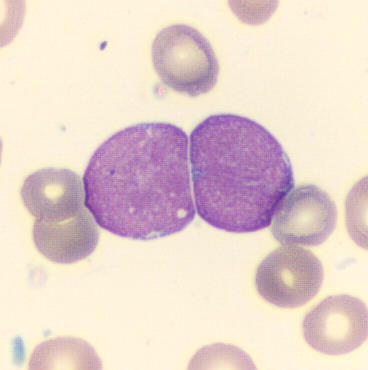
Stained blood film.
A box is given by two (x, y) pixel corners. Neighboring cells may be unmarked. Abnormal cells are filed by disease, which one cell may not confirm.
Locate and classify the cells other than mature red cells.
Lymphoblast: (82, 119)-(194, 243)
Lymphoblast: (189, 110)-(295, 235)